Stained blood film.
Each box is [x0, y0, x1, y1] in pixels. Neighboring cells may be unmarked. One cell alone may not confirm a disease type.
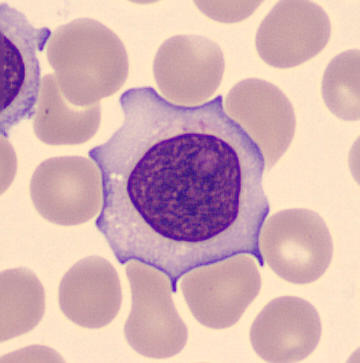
[90, 85, 266, 290]: marginal zone lymphoma cell